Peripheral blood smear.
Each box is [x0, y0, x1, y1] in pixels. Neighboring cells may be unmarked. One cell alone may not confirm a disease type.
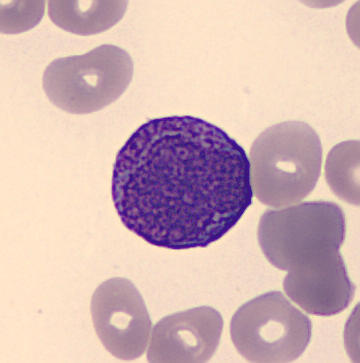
Acute promyelocytic leukemia (AML-M3) cell: [107, 114, 254, 253]